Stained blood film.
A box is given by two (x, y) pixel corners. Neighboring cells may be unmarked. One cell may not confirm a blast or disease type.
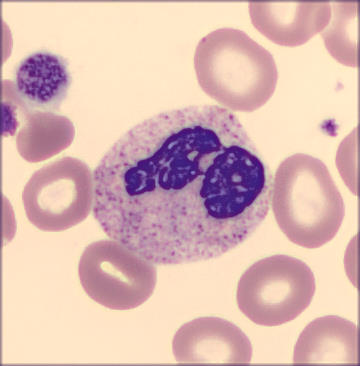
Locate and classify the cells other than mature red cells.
Neutrophil: (90, 103)-(271, 266)